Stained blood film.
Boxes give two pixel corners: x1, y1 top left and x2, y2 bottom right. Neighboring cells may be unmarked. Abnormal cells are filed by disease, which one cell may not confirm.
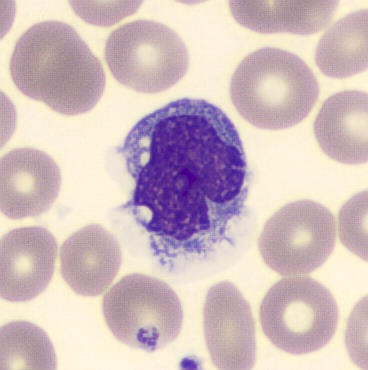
Monocyte: x1=113 y1=95 x2=255 y2=280